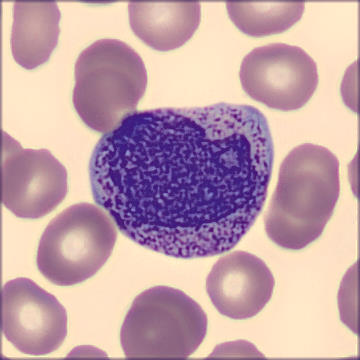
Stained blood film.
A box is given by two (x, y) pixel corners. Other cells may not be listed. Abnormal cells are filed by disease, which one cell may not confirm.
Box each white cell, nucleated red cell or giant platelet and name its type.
Acute promyelocytic leukemia (AML-M3) cell: (86, 100)-(277, 261)